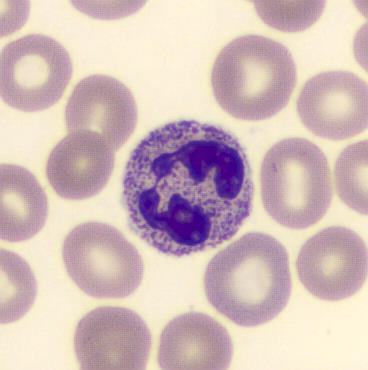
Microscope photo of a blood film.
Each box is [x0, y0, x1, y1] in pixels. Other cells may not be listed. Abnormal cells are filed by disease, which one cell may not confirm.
[120, 116, 258, 260]: neutrophil